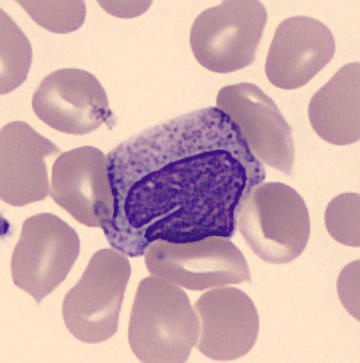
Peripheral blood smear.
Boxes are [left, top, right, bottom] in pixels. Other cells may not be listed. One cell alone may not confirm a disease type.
[94, 107, 262, 261]: metamyelocyte